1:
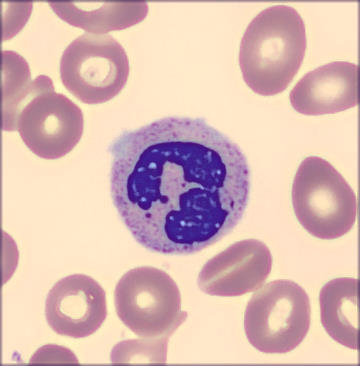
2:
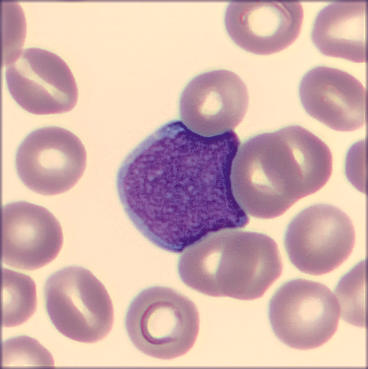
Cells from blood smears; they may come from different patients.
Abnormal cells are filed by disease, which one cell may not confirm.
1: neutrophil
2: undifferentiated blast